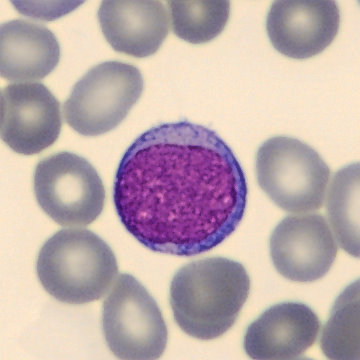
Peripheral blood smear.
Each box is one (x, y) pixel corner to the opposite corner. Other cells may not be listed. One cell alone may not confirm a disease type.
(108, 116) to (251, 259): undifferentiated blast